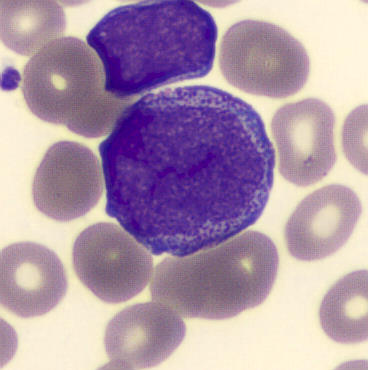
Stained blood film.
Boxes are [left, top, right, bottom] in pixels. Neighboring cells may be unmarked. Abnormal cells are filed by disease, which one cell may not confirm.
[85, 0, 216, 82]: undifferentiated blast
[98, 82, 277, 258]: promyelocyte